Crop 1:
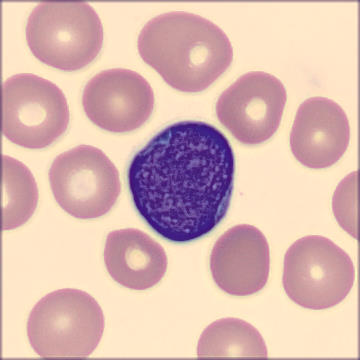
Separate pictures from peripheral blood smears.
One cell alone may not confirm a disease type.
Undifferentiated blast.
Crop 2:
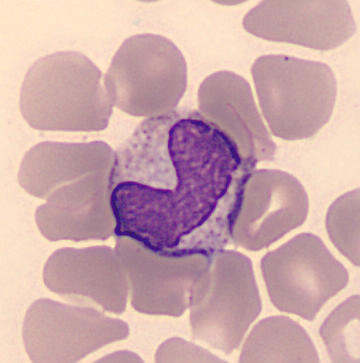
Metamyelocyte.
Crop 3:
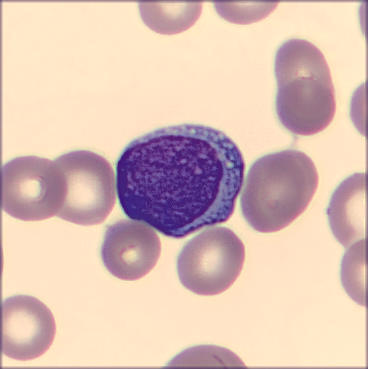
Lymphocyte.